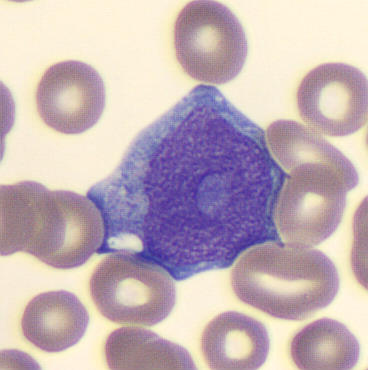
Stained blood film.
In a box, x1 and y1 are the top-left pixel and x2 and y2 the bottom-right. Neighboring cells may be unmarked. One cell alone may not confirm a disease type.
Myeloblast: x1=87 y1=80 x2=288 y2=281